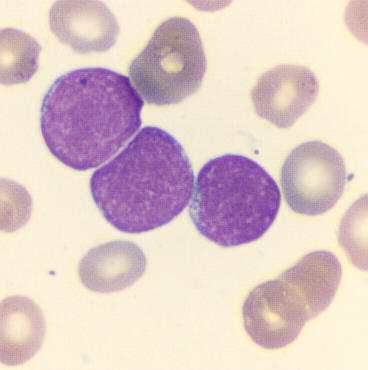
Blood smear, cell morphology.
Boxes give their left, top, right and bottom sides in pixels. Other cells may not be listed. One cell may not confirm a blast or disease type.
Lymphoblast: left=37, top=64, right=142, bottom=172
Lymphoblast: left=89, top=124, right=195, bottom=234
Lymphoblast: left=188, top=150, right=281, bottom=249
3 cells are marked: lymphoblast (3).